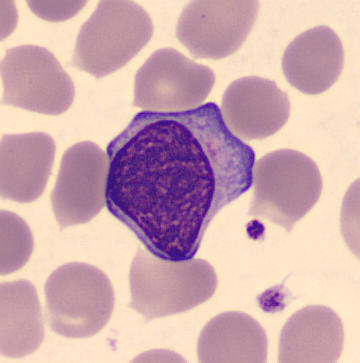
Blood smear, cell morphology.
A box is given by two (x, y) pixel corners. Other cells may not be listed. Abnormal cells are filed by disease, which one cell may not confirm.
Hyperbasophilic/activated lymphocyte: (100, 103)-(252, 262)